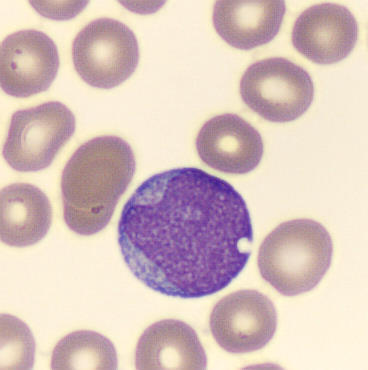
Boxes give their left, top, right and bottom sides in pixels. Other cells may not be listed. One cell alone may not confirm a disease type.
Blood smear, cell morphology.
Undifferentiated blast: left=114, top=162, right=255, bottom=301